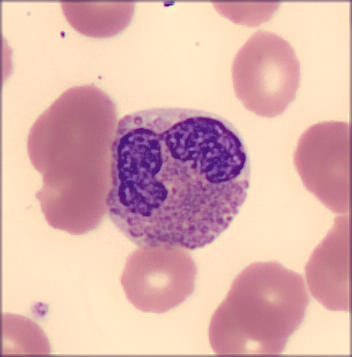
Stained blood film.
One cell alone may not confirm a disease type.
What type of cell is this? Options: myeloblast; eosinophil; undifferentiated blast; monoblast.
Eosinophil.